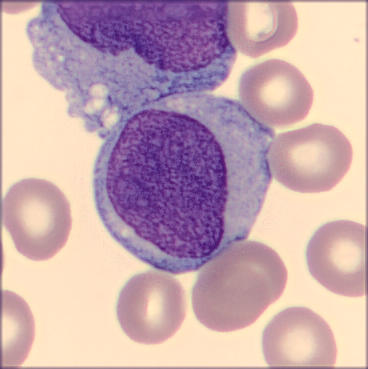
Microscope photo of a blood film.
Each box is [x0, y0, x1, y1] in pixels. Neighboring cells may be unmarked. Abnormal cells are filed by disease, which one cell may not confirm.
[18, 5, 238, 111]: monoblast
[91, 90, 272, 275]: monoblast